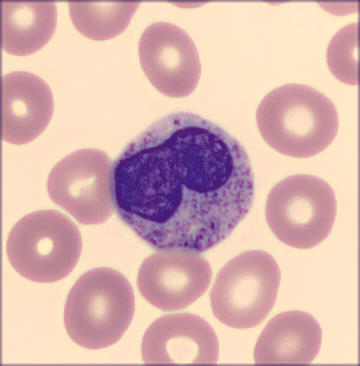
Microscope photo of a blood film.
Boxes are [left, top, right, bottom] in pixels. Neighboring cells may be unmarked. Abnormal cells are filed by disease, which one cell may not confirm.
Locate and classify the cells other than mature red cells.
Metamyelocyte: [108, 108, 257, 254]